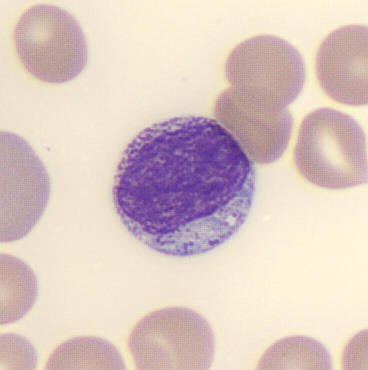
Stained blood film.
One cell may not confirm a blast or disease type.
Cell type: myelocyte.